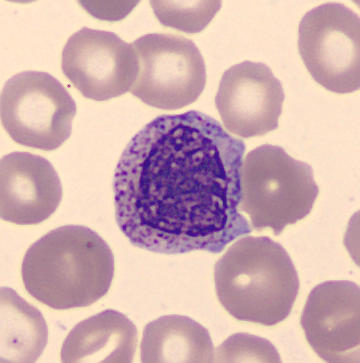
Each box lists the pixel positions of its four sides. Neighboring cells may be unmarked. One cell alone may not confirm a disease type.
Stained blood film.
left=109, top=110, right=247, bottom=256: myelocyte